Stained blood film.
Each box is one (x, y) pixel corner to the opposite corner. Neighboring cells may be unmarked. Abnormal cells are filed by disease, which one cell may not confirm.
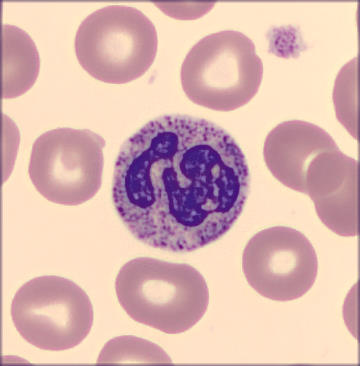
Neutrophil: (110, 112) to (251, 255)